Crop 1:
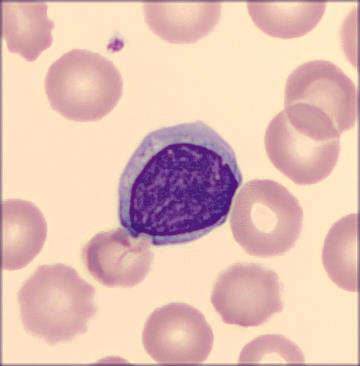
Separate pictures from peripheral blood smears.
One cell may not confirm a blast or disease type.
Lymphocyte.
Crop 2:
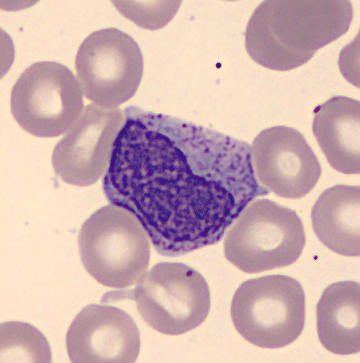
Metamyelocyte.
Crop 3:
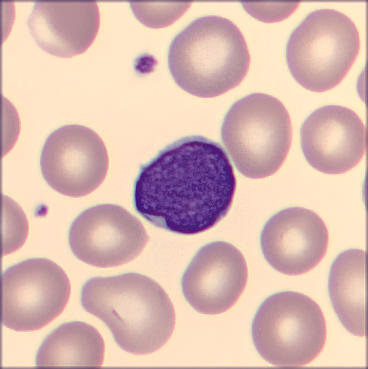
Follicular lymphoma cell.
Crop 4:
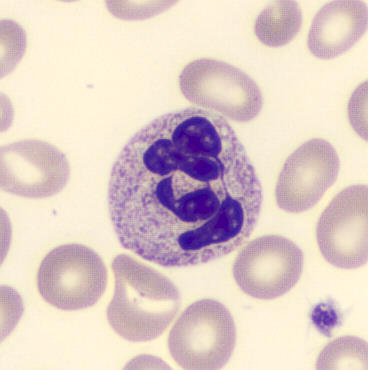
Neutrophil.
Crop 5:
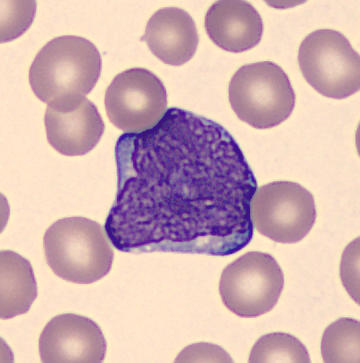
Lymphoblast.
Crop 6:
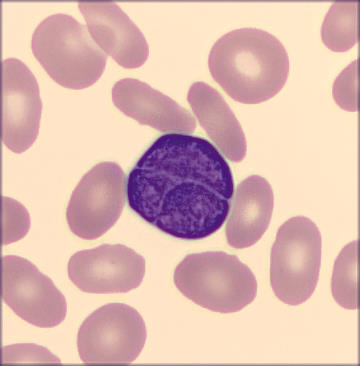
Lymphoblast.
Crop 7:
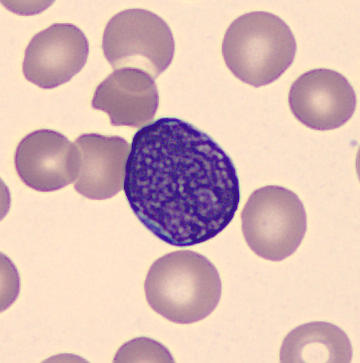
Lymphoblast.
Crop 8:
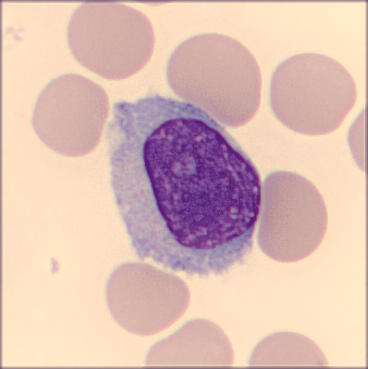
Marginal zone lymphoma cell.